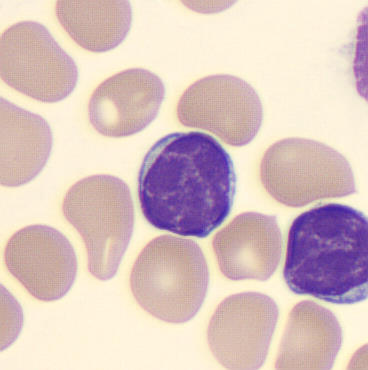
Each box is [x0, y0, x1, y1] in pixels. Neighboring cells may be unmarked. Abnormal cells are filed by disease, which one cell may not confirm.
Stained blood film.
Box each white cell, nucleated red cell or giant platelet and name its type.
3 cells are marked: chronic lymphocytic leukemia cell (3).
Chronic lymphocytic leukemia cell: [135, 127, 240, 238]
Chronic lymphocytic leukemia cell: [281, 200, 367, 306]
Chronic lymphocytic leukemia cell: [349, 0, 368, 117]